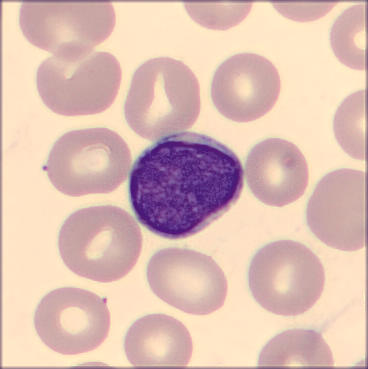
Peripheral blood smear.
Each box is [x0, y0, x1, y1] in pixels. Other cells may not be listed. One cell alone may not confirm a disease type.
[127, 130, 243, 240]: chronic lymphocytic leukemia cell